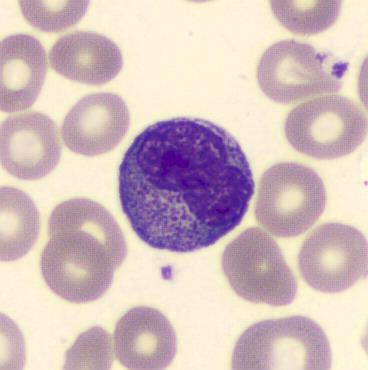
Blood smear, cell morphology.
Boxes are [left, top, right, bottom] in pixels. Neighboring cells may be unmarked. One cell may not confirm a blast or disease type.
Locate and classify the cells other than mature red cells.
Metamyelocyte: [114, 114, 258, 256]